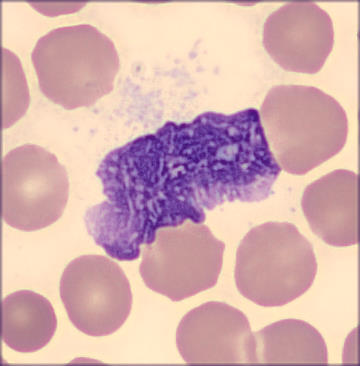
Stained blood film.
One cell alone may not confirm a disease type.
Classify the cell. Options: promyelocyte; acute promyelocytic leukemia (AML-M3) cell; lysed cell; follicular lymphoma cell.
This is a lysed cell.